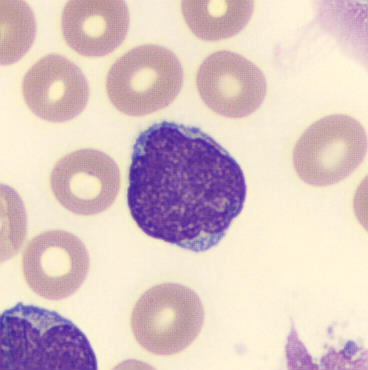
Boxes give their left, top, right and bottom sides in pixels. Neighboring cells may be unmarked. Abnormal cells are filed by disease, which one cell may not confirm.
Blood smear, cell morphology.
Mantle cell lymphoma cell: left=124, top=118, right=249, bottom=254